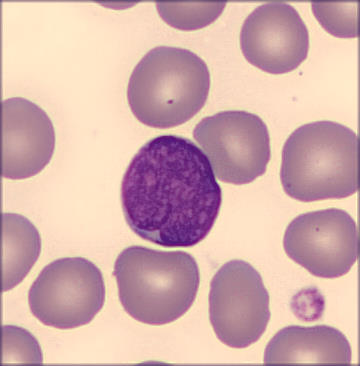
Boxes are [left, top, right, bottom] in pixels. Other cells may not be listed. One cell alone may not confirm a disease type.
Peripheral blood smear.
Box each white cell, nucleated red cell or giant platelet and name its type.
Follicular lymphoma cell: [119, 133, 220, 248]